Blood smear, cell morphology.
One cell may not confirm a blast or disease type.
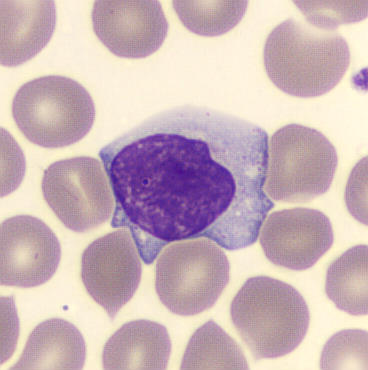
This is a hyperbasophilic/activated lymphocyte.